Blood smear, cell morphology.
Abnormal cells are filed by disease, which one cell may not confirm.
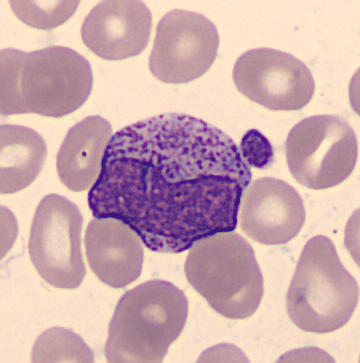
The cell is a metamyelocyte.